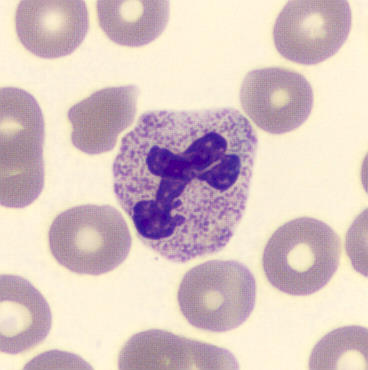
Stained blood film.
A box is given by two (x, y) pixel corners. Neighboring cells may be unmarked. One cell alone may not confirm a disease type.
Neutrophil: (111, 102)-(260, 264)